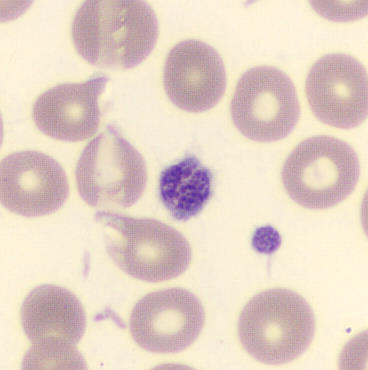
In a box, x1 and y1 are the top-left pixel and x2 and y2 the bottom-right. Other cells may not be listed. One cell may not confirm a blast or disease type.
Peripheral blood smear.
Giant platelet: x1=155 y1=156 x2=215 y2=220